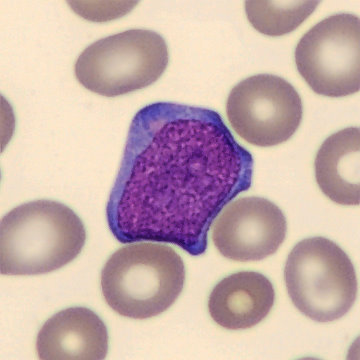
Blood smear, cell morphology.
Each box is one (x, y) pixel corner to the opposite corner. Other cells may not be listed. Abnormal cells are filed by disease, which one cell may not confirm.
Undifferentiated blast: (103, 98) to (255, 256)